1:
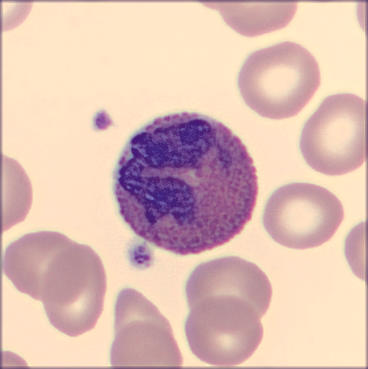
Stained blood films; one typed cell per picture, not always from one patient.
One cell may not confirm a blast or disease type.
Eosinophil.
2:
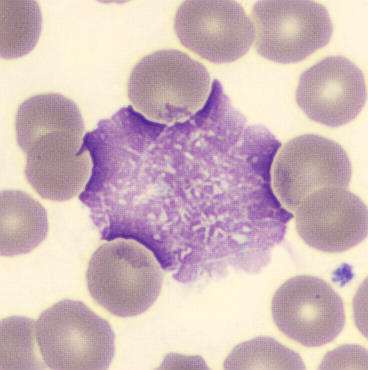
Lysed cell.
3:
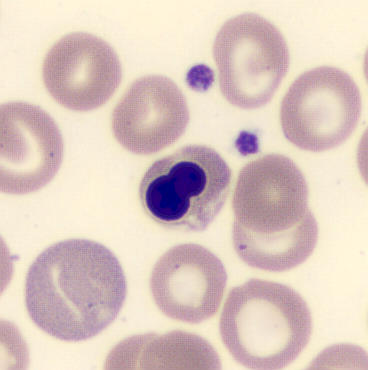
Erythroblast.